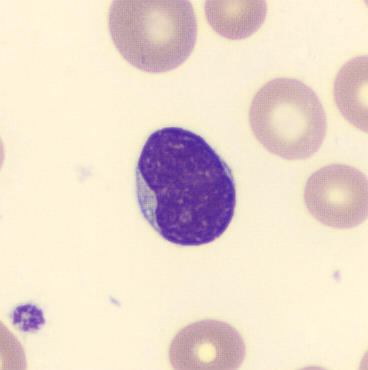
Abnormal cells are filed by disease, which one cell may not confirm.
Stained blood film.
Classified as a mantle cell lymphoma cell.